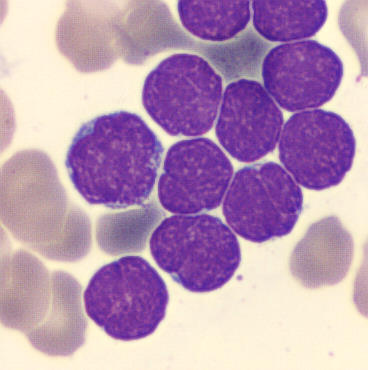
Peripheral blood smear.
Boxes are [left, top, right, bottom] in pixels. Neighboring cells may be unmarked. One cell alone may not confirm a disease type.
6 cells are marked: follicular lymphoma cell (6).
[65, 110, 162, 206]: follicular lymphoma cell
[83, 254, 169, 341]: follicular lymphoma cell
[148, 211, 242, 293]: follicular lymphoma cell
[157, 138, 231, 213]: follicular lymphoma cell
[216, 79, 282, 162]: follicular lymphoma cell
[222, 161, 305, 242]: follicular lymphoma cell